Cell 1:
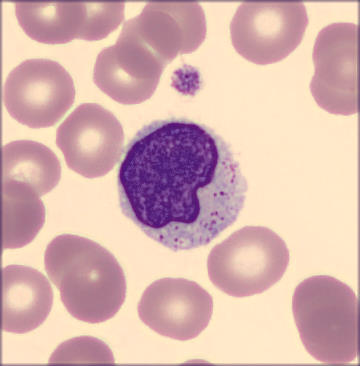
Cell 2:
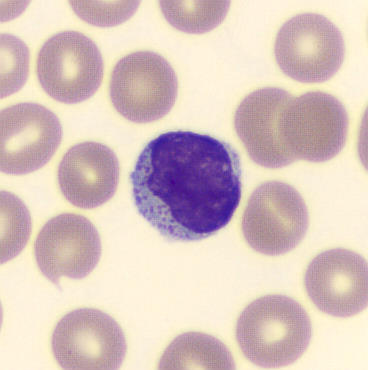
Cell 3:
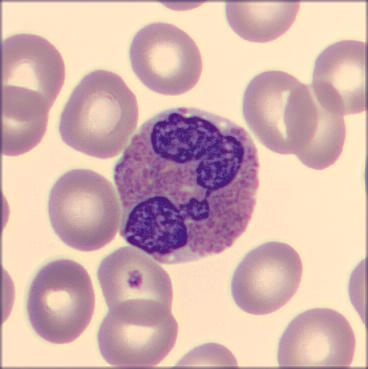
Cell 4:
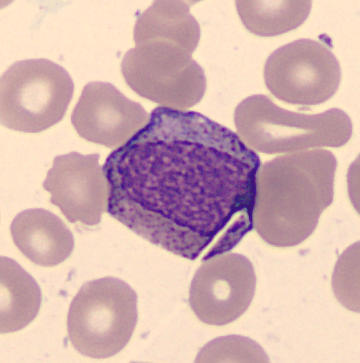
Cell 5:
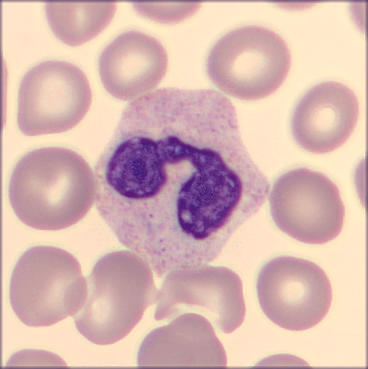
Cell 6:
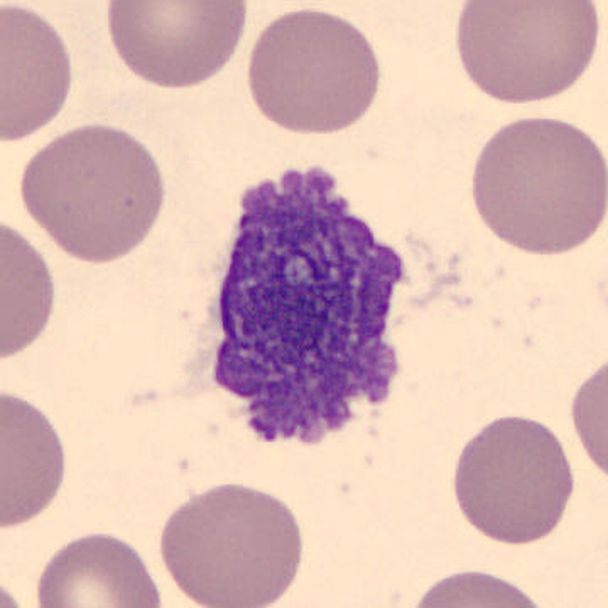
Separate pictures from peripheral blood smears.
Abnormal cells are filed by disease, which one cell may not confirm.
Cell 1: large granular lymphocyte
Cell 2: large granular lymphocyte
Cell 3: eosinophil
Cell 4: myelocyte
Cell 5: neutrophil
Cell 6: lysed cell